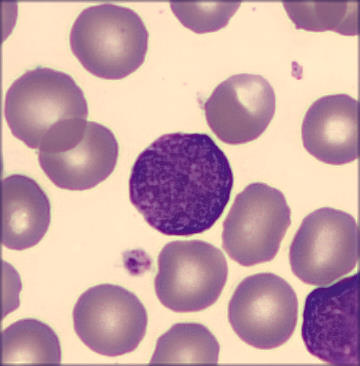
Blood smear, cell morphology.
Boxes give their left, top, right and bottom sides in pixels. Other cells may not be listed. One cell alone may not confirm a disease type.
Follicular lymphoma cell: left=126, top=131, right=234, bottom=238
Follicular lymphoma cell: left=278, top=255, right=360, bottom=366